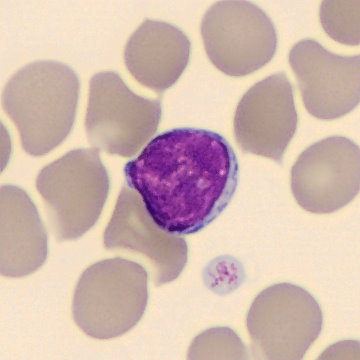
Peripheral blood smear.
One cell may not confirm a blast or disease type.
Chronic lymphocytic leukemia cell.